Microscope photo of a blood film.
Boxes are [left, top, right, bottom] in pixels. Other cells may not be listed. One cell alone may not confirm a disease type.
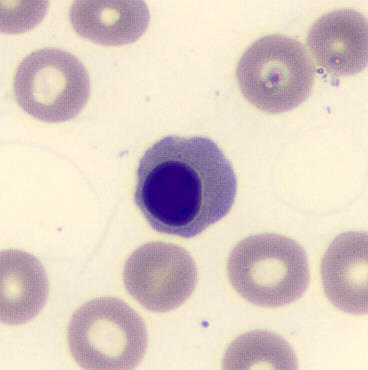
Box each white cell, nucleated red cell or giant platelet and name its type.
Erythroblast: [134, 132, 239, 240]